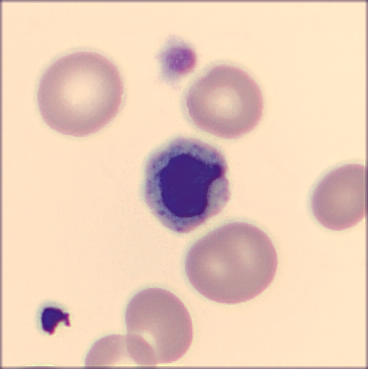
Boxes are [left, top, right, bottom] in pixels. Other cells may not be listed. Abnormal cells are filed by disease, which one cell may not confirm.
Microscope photo of a blood film.
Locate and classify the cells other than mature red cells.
Erythroblast: [142, 135, 230, 233]